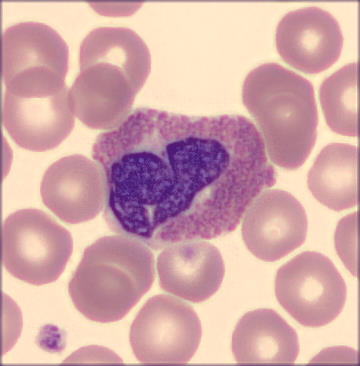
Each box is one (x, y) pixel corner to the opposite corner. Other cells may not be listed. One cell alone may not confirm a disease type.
Stained blood film.
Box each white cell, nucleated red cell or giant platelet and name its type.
Eosinophil: (91, 104) to (273, 247)